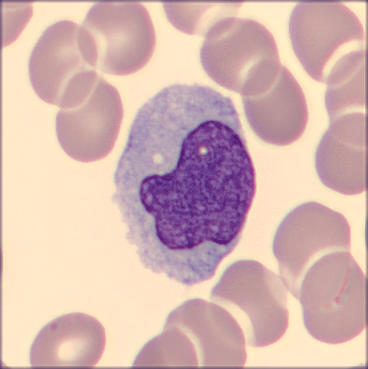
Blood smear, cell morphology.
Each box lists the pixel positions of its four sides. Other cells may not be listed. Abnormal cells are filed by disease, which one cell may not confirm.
Monocyte: left=113, top=83, right=256, bottom=288